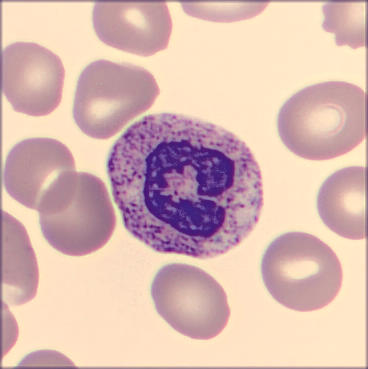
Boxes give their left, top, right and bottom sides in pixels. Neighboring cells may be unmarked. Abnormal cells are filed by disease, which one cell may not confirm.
Blood smear, cell morphology.
left=106, top=108, right=264, bottom=258: neutrophil